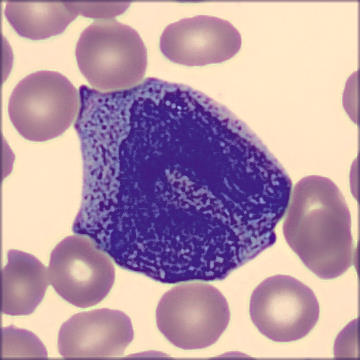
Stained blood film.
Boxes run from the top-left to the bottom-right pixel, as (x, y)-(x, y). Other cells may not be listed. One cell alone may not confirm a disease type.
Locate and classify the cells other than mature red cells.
Acute promyelocytic leukemia (AML-M3) cell: (74, 75)-(289, 287)